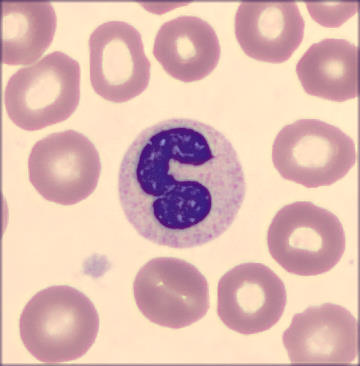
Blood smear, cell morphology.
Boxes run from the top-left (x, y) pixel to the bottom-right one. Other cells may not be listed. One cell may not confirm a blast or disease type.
(116, 117) to (246, 249): neutrophil